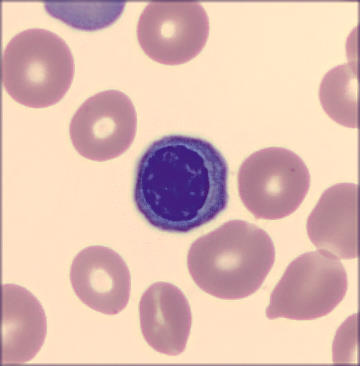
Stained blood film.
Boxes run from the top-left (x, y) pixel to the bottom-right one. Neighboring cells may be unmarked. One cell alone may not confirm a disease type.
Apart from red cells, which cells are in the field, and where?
Erythroblast: (131, 132) to (229, 234)